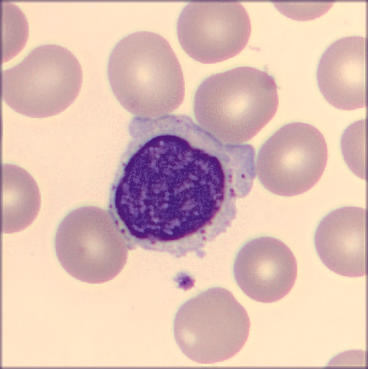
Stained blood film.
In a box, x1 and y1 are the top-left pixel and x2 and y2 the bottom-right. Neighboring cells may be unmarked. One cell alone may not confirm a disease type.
Large granular lymphocyte: x1=106 y1=112 x2=249 y2=259